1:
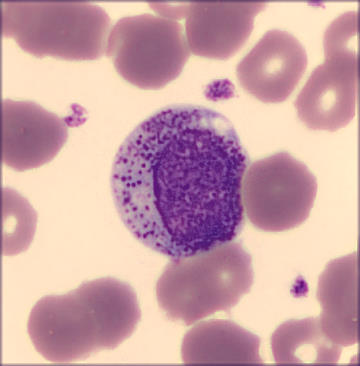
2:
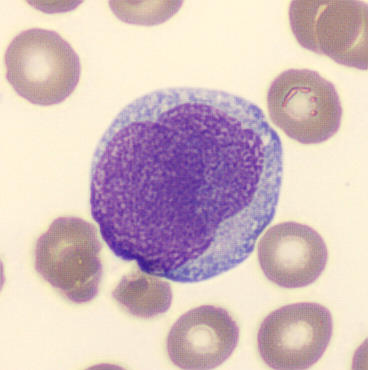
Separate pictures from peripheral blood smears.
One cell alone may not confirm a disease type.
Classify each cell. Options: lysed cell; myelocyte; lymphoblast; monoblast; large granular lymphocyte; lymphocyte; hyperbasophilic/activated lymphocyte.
1: myelocyte
2: monoblast